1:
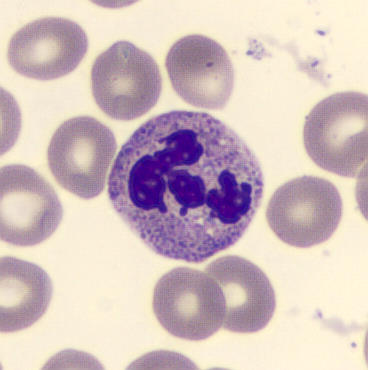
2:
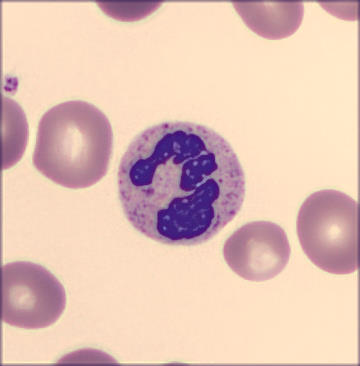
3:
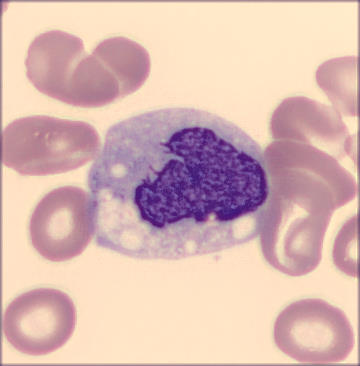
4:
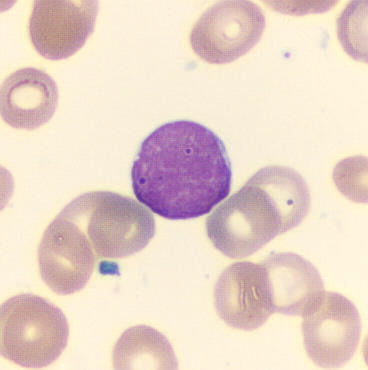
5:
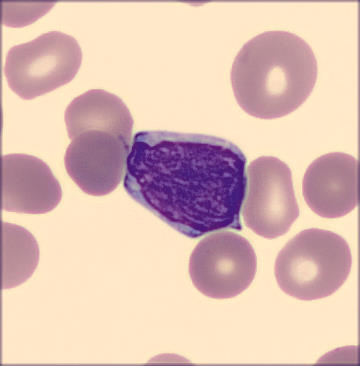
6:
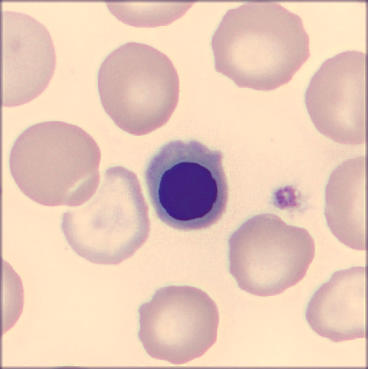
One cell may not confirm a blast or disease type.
Cells from blood smears; they may come from different patients.
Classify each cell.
1: neutrophil
2: neutrophil
3: monocyte
4: lymphoblast
5: follicular lymphoma cell
6: erythroblast